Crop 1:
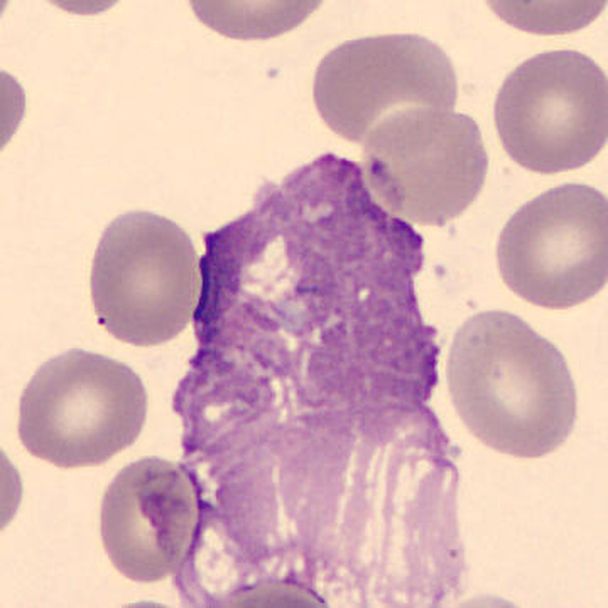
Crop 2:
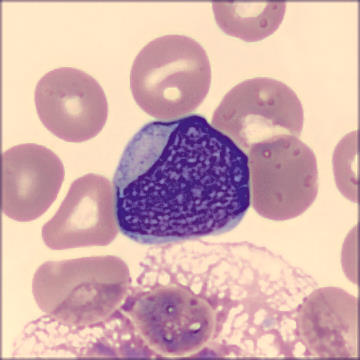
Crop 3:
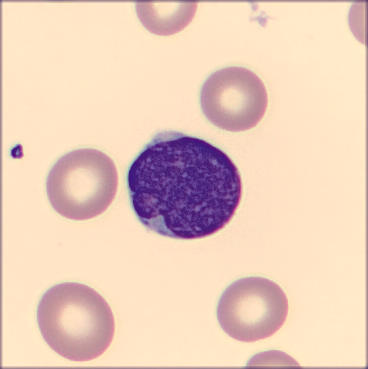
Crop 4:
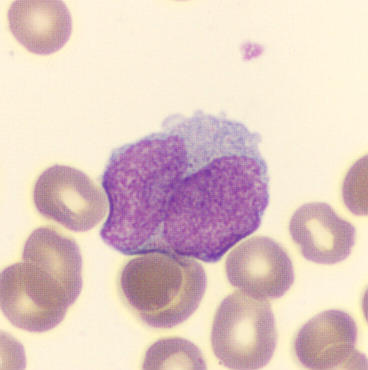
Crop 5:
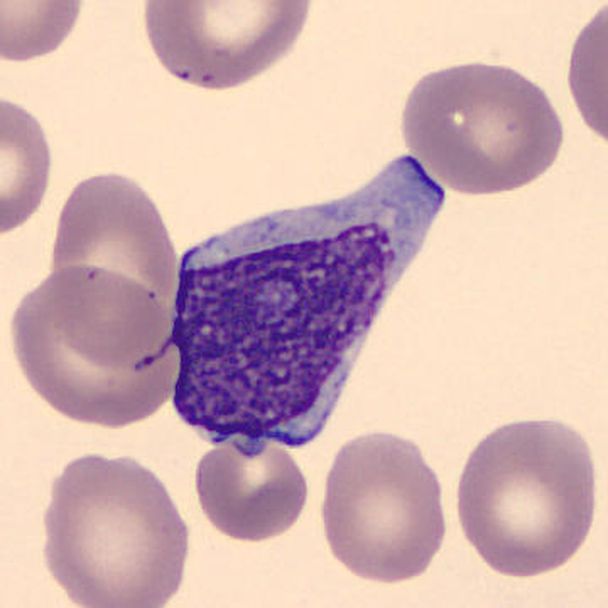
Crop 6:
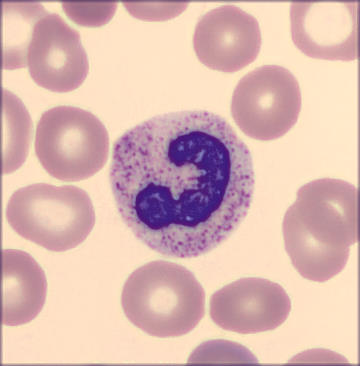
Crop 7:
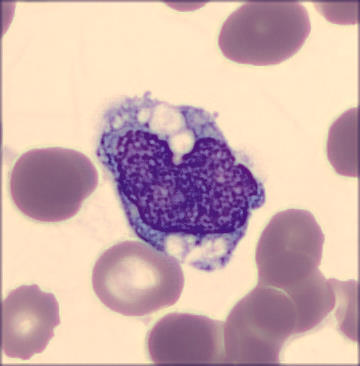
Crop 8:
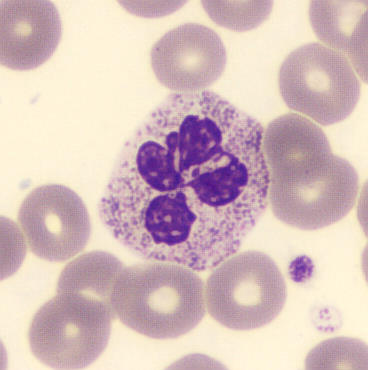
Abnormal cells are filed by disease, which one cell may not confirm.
Cells from blood smears; they may come from different patients.
Crop 1: lysed cell
Crop 2: undifferentiated blast
Crop 3: lymphoblast
Crop 4: acute promyelocytic leukemia (AML-M3) cell
Crop 5: myeloblast
Crop 6: neutrophil
Crop 7: monocyte
Crop 8: neutrophil